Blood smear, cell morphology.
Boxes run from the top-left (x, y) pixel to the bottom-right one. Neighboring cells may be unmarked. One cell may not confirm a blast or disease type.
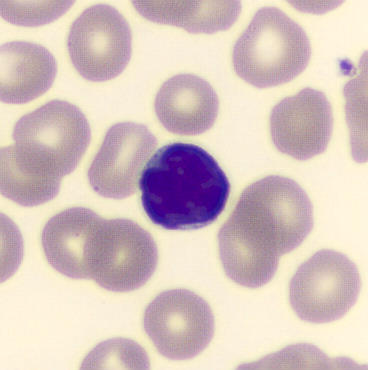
(137, 138) to (233, 232): chronic lymphocytic leukemia cell